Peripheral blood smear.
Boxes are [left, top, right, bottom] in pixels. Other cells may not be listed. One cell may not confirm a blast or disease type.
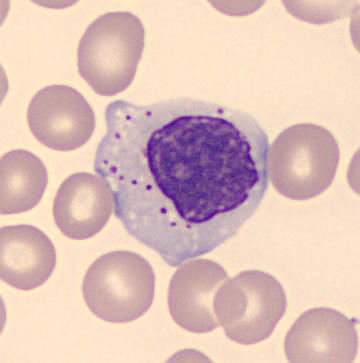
Large granular lymphocyte: [84, 83, 236, 250]